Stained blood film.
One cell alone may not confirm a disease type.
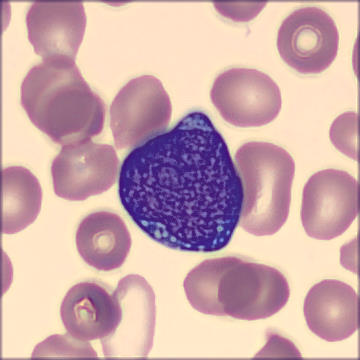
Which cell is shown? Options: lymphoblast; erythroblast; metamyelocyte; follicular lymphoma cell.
The cell is a lymphoblast.